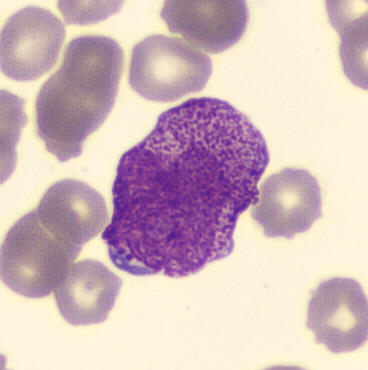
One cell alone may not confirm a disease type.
Peripheral blood smear.
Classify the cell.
The cell is an acute promyelocytic leukemia (AML-M3) cell.